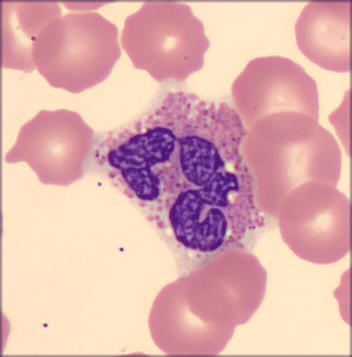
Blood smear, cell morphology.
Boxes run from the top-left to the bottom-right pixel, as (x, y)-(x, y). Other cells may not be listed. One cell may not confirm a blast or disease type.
(100, 86)-(261, 273): eosinophil